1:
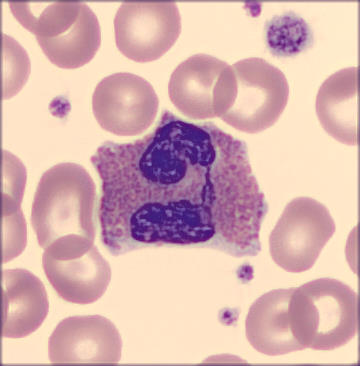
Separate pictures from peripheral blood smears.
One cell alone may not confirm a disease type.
Eosinophil.
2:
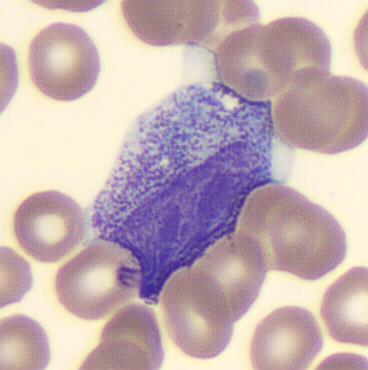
Promyelocyte.